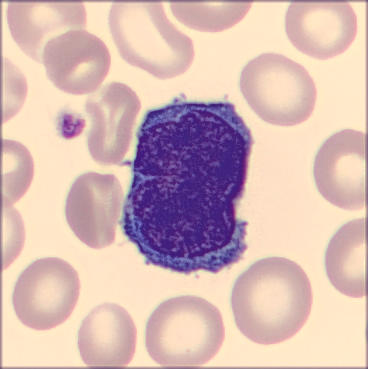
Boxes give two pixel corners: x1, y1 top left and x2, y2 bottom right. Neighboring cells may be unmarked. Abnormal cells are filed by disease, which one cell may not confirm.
Peripheral blood smear.
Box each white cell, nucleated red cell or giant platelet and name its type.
Sézary cell: x1=118 y1=97 x2=256 y2=275